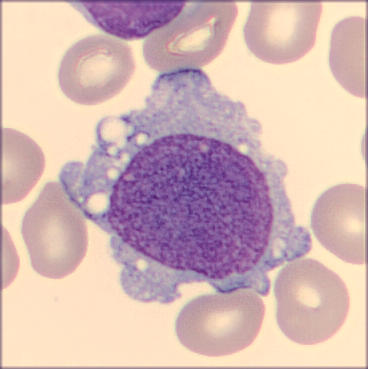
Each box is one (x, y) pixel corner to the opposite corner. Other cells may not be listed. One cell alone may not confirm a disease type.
Peripheral blood smear.
Monoblast: (68, 63) to (303, 303)